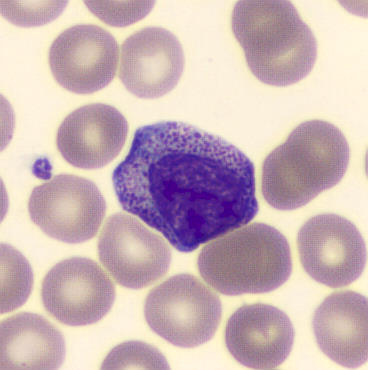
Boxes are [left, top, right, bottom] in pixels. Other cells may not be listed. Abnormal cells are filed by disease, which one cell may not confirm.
Blood smear, cell morphology.
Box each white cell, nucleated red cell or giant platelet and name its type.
Myelocyte: [111, 115, 260, 252]